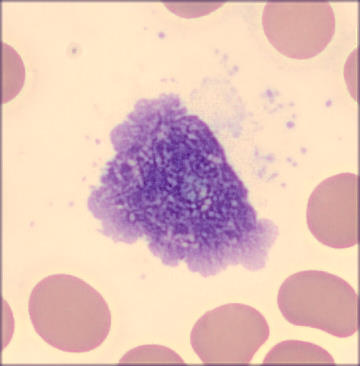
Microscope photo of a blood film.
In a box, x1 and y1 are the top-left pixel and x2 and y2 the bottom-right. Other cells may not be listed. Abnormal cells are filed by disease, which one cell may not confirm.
Lysed cell: x1=84 y1=93 x2=274 y2=277